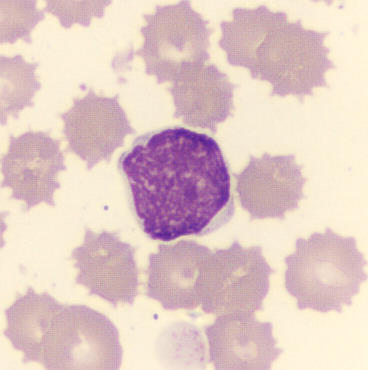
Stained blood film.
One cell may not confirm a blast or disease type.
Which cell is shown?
The cell is an undifferentiated blast.